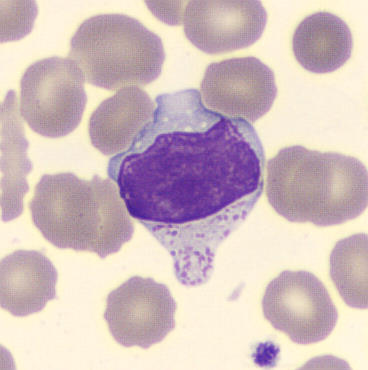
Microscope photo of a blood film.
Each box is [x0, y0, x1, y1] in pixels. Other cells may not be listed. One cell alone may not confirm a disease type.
Large granular lymphocyte: [110, 88, 267, 288]